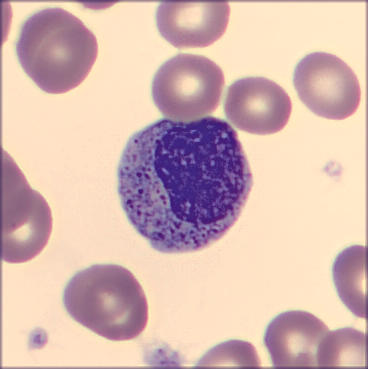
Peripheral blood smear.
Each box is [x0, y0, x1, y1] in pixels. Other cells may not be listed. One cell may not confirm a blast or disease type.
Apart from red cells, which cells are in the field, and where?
Myelocyte: [115, 111, 253, 256]